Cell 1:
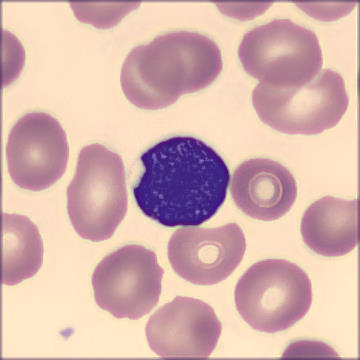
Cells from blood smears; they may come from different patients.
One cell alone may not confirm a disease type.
Lymphoblast.
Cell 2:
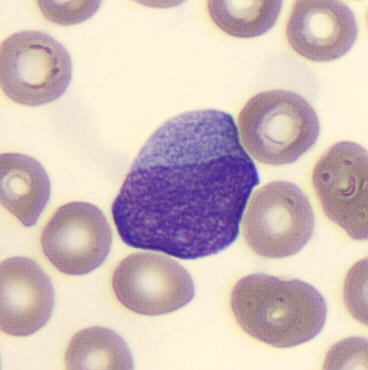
Myeloblast.
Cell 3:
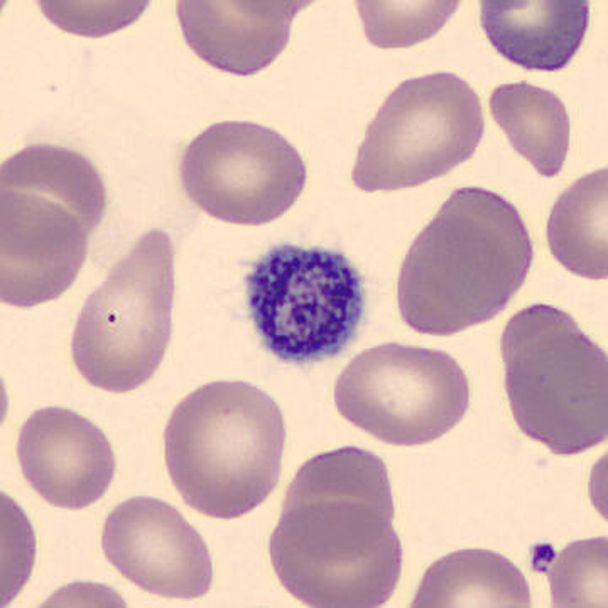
Giant platelet.